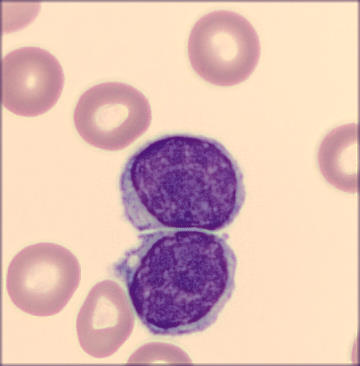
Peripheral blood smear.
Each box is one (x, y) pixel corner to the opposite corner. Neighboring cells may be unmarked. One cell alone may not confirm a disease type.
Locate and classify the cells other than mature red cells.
Chronic lymphocytic leukemia cell: (117, 227) to (237, 337)
Chronic lymphocytic leukemia cell: (119, 131) to (245, 237)